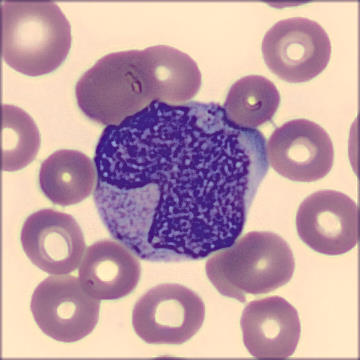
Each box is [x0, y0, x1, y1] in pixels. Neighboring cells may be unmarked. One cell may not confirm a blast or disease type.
Blood smear, cell morphology.
Acute promyelocytic leukemia (AML-M3) cell: [90, 99, 264, 264]